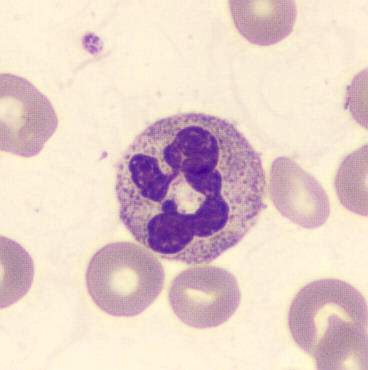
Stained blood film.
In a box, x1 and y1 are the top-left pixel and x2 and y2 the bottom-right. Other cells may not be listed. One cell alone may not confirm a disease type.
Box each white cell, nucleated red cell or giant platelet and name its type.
Neutrophil: x1=113 y1=109 x2=267 y2=266